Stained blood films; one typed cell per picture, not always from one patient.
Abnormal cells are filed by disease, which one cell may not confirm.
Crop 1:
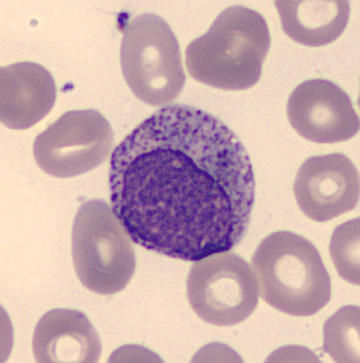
Myelocyte.
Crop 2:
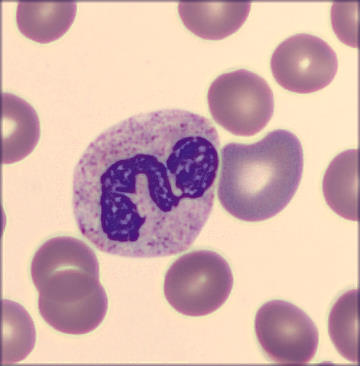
Neutrophil.
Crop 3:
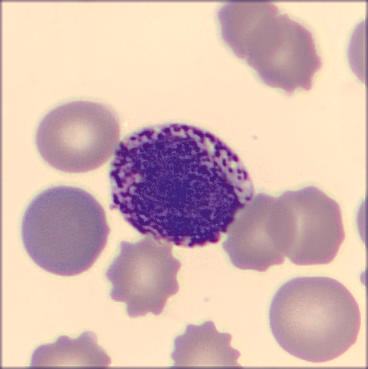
Basophil.
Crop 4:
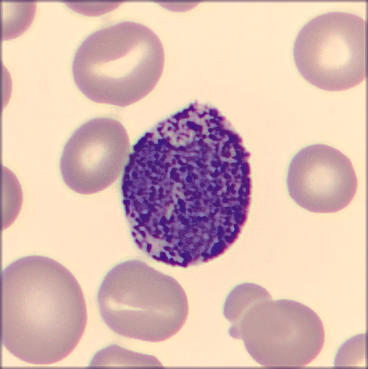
Basophil.